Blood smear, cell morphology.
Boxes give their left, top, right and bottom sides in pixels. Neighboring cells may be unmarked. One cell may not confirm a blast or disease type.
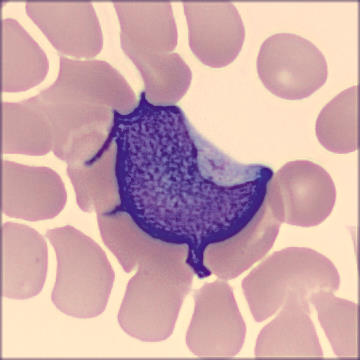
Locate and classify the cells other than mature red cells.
Myeloblast: left=104, top=97, right=281, bottom=280